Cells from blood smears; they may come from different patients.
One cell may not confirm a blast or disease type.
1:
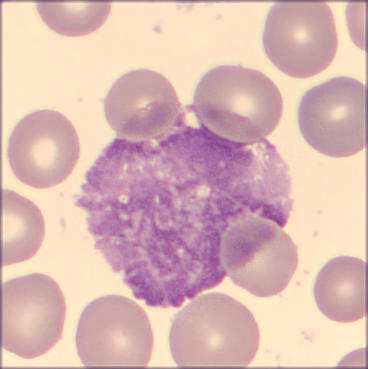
Lysed cell.
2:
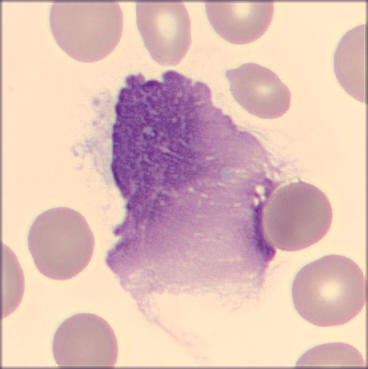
Lysed cell.
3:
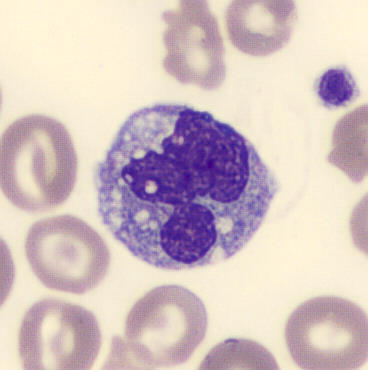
Monocyte.
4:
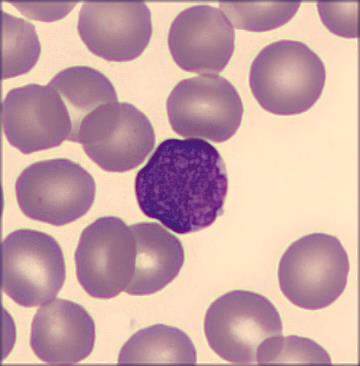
Follicular lymphoma cell.